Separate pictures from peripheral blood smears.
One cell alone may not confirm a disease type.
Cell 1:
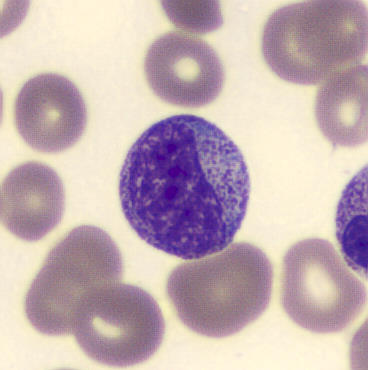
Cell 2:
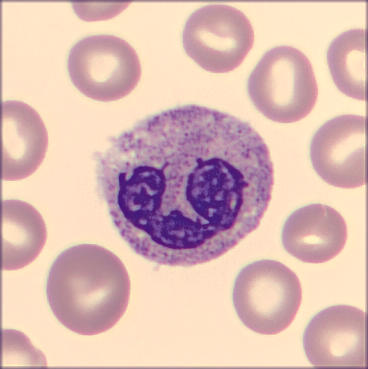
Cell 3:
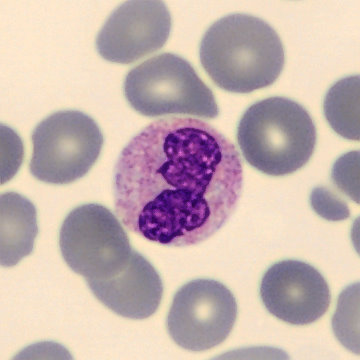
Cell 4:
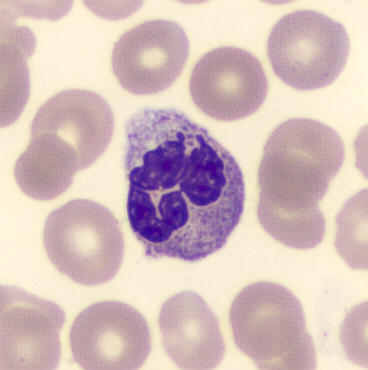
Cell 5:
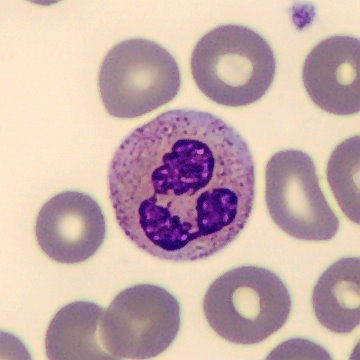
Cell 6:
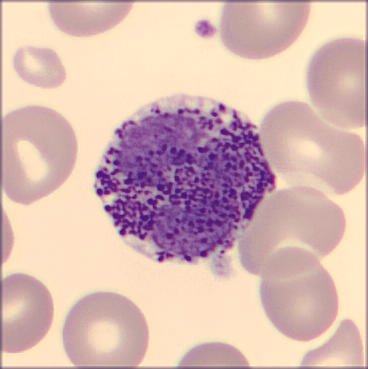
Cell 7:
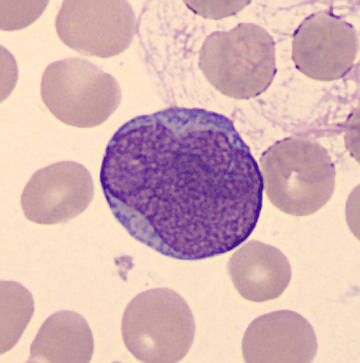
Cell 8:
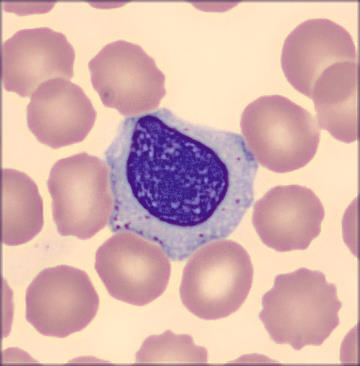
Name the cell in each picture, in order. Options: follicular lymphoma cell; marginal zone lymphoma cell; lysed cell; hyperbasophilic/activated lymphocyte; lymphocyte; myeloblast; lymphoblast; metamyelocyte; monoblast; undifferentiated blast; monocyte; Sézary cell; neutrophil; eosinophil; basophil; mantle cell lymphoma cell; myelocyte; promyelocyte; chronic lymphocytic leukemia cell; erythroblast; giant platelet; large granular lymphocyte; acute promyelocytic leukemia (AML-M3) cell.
Cell 1: myelocyte
Cell 2: neutrophil
Cell 3: neutrophil
Cell 4: neutrophil
Cell 5: neutrophil
Cell 6: basophil
Cell 7: mantle cell lymphoma cell
Cell 8: marginal zone lymphoma cell